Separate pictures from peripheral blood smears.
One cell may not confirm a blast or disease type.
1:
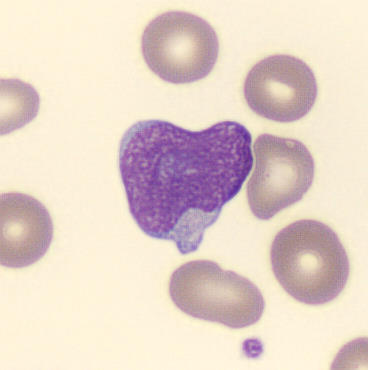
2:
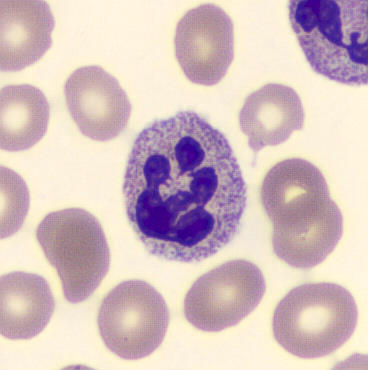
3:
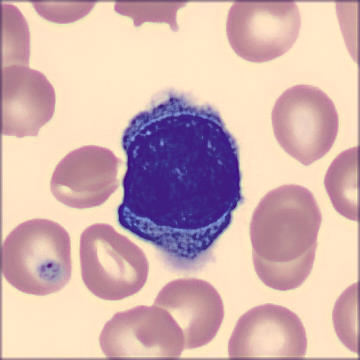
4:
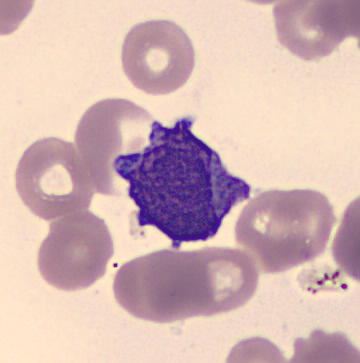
1: undifferentiated blast
2: neutrophil
3: Sézary cell
4: acute promyelocytic leukemia (AML-M3) cell